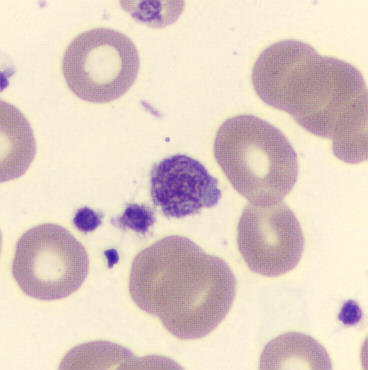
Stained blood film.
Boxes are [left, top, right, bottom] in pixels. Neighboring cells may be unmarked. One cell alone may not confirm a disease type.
Giant platelet: [148, 155, 222, 219]